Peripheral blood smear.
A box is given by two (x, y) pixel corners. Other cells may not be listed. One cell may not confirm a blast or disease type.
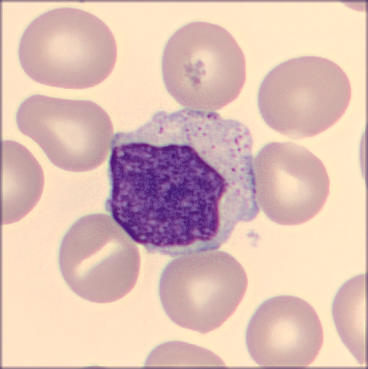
(103, 105)-(257, 257): large granular lymphocyte